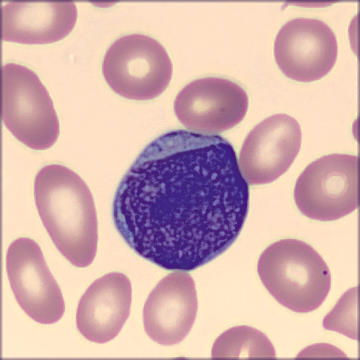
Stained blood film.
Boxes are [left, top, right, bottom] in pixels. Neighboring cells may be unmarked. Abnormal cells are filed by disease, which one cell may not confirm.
[110, 129, 252, 273]: undifferentiated blast